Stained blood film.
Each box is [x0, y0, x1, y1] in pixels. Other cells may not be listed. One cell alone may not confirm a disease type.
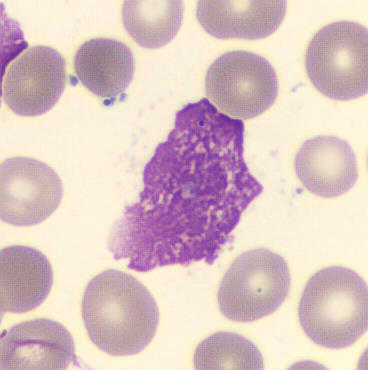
[108, 99, 262, 274]: lysed cell